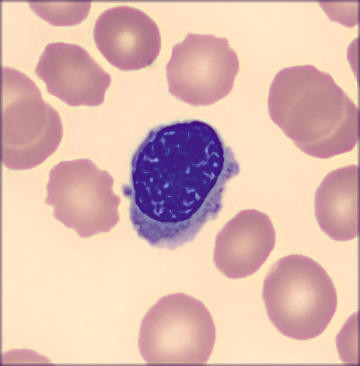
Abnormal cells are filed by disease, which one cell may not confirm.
Blood smear, cell morphology.
Classified as a lymphocyte.